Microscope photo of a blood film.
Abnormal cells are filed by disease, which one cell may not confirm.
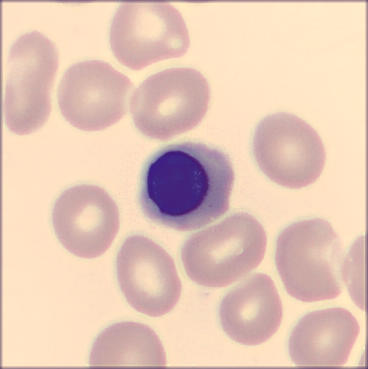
Erythroblast.